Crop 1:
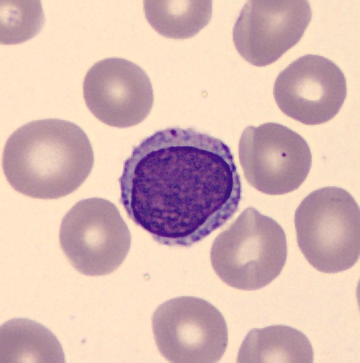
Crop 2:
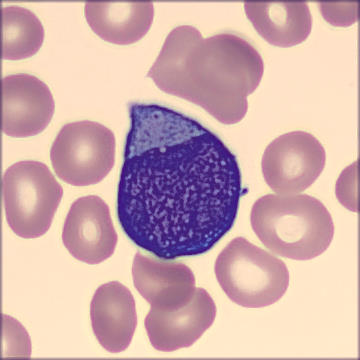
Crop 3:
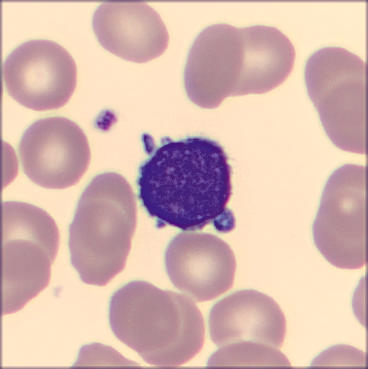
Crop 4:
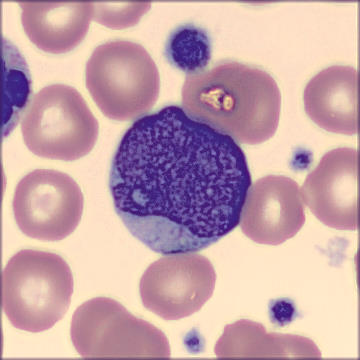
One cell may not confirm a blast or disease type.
Cells from blood smears; they may come from different patients.
Crop 1: large granular lymphocyte
Crop 2: lymphoblast
Crop 3: lymphocyte
Crop 4: myeloblast